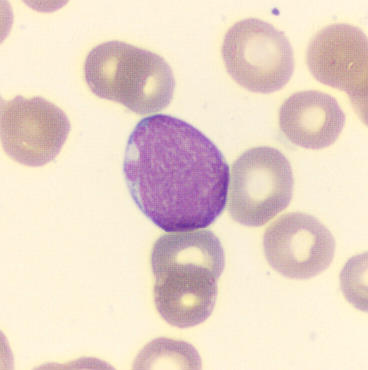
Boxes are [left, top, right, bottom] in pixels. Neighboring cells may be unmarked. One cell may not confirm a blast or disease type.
Stained blood film.
Lymphoblast: [120, 111, 233, 235]